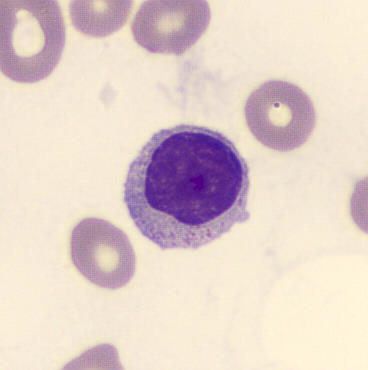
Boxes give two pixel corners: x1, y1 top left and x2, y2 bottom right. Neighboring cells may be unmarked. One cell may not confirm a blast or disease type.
Blood smear, cell morphology.
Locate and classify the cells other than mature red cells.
Large granular lymphocyte: x1=122 y1=122 x2=251 y2=251